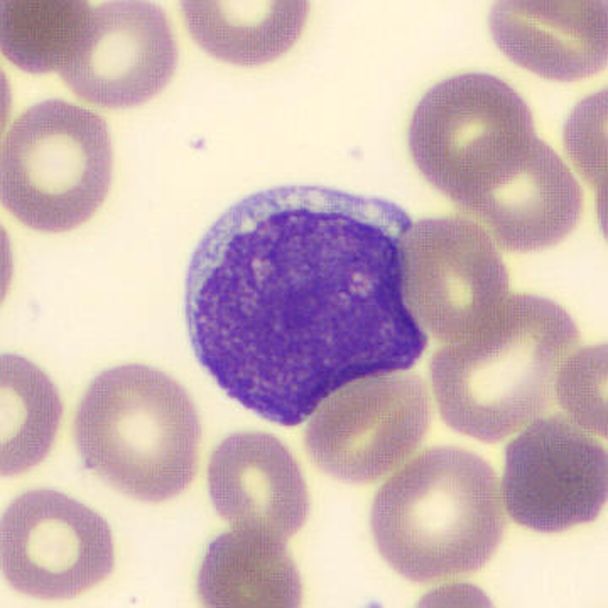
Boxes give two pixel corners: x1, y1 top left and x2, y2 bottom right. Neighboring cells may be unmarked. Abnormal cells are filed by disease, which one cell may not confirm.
Blood smear, cell morphology.
x1=178 y1=173 x2=426 y2=429: myeloblast